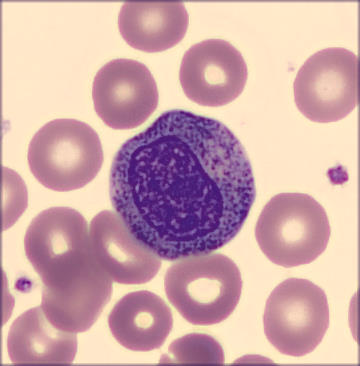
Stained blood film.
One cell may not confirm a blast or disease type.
This is a myelocyte.